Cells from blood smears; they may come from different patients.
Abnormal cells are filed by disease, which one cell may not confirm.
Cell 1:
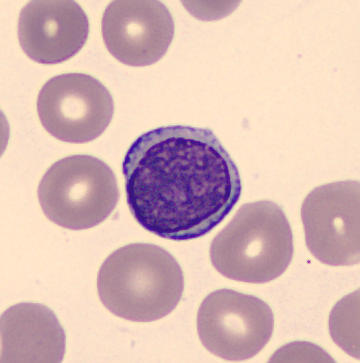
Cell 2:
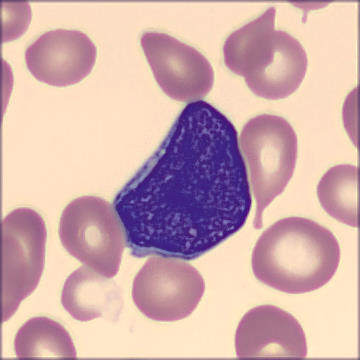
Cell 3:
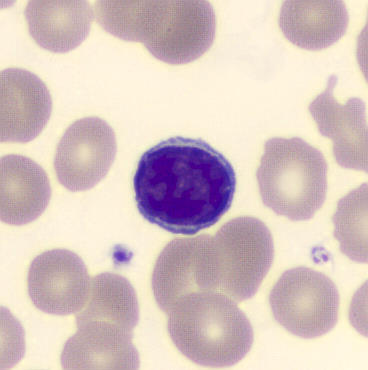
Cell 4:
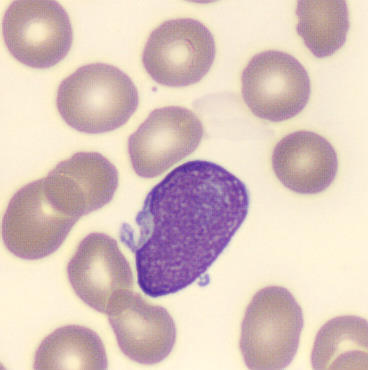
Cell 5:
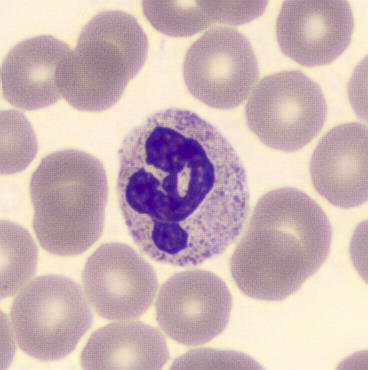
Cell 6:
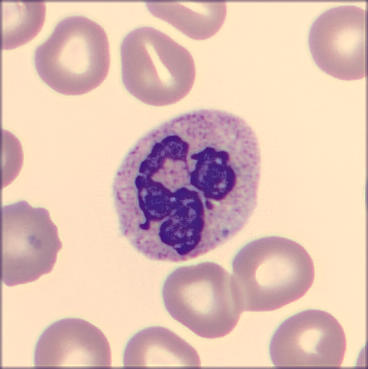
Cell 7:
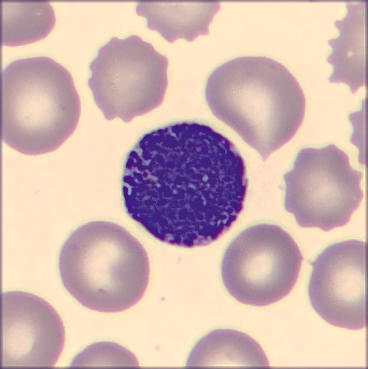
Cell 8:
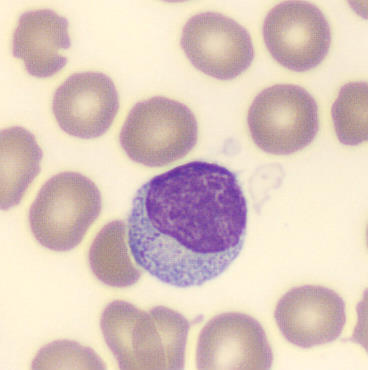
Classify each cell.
Cell 1: chronic lymphocytic leukemia cell
Cell 2: undifferentiated blast
Cell 3: chronic lymphocytic leukemia cell
Cell 4: undifferentiated blast
Cell 5: neutrophil
Cell 6: neutrophil
Cell 7: basophil
Cell 8: large granular lymphocyte